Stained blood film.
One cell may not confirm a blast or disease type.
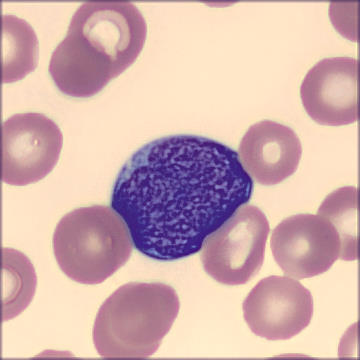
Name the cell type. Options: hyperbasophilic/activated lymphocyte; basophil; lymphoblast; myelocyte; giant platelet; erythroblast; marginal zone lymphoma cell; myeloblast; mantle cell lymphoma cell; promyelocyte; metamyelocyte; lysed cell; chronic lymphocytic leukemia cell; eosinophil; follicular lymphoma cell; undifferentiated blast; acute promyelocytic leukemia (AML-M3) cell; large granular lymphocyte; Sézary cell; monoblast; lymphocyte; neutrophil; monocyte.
Undifferentiated blast.